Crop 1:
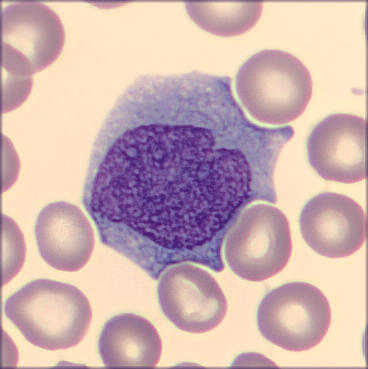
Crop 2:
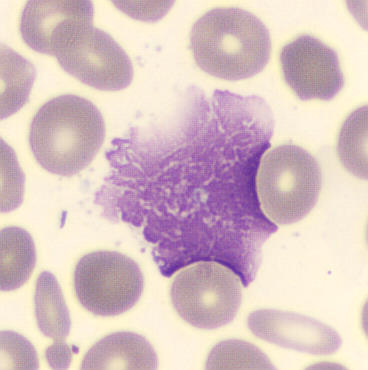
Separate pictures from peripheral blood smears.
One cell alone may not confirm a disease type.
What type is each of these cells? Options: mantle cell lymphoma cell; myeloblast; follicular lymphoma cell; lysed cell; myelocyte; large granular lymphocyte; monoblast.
Crop 1: monoblast
Crop 2: lysed cell